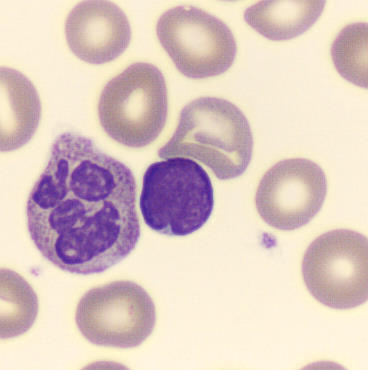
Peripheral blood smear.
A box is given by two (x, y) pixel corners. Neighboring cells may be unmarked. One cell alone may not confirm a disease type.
Neutrophil: (13, 137)-(132, 277)
Follicular lymphoma cell: (137, 154)-(217, 239)